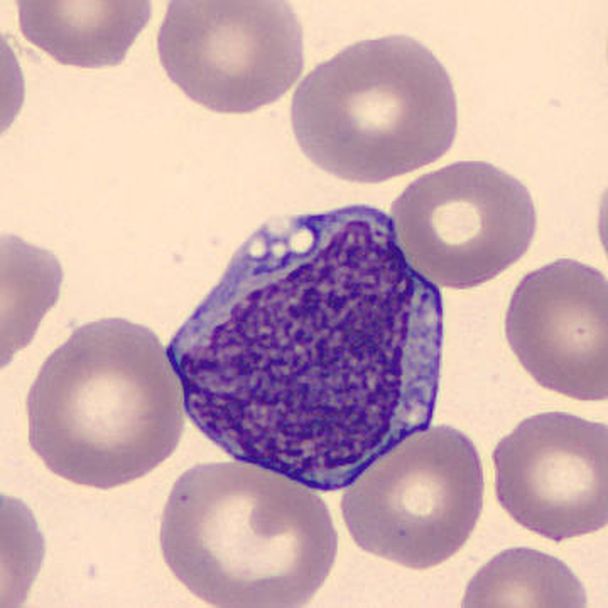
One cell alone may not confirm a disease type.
Peripheral blood smear.
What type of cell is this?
Hyperbasophilic/activated lymphocyte.